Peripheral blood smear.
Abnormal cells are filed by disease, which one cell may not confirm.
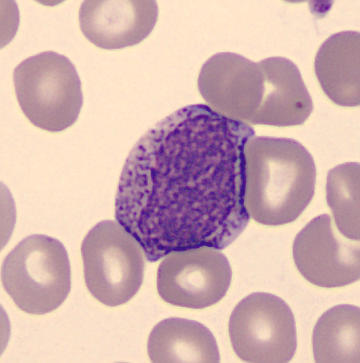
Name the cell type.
This is a myelocyte.